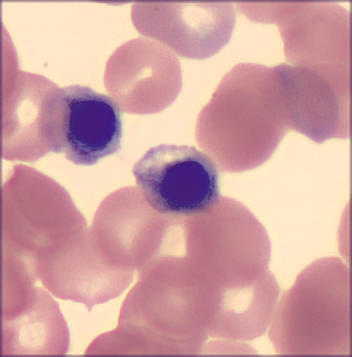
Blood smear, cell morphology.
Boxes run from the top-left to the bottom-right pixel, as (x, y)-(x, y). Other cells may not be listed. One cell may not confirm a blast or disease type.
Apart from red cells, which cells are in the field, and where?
Erythroblast: (56, 85)-(125, 165)
Erythroblast: (131, 141)-(220, 214)